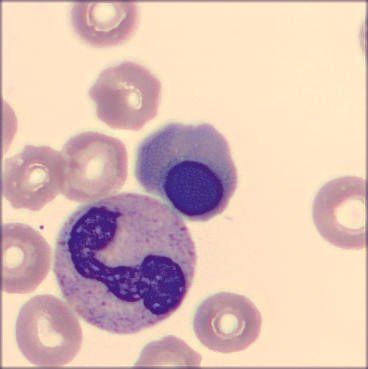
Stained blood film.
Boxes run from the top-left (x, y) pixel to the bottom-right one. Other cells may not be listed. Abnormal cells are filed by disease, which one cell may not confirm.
Neutrophil: (33, 188) to (215, 318)
Erythroblast: (134, 120) to (237, 220)